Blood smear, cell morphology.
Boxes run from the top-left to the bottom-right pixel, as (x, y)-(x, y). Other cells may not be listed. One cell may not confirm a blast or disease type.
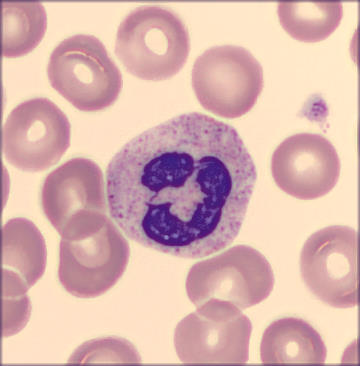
Neutrophil: (104, 112)-(256, 261)